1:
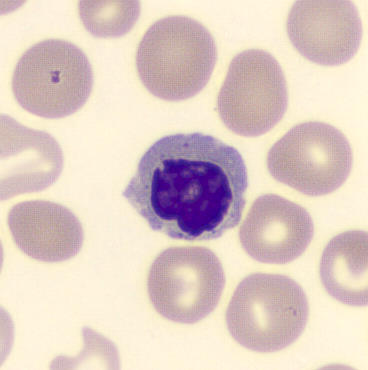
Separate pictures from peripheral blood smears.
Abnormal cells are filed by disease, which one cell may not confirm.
Erythroblast.
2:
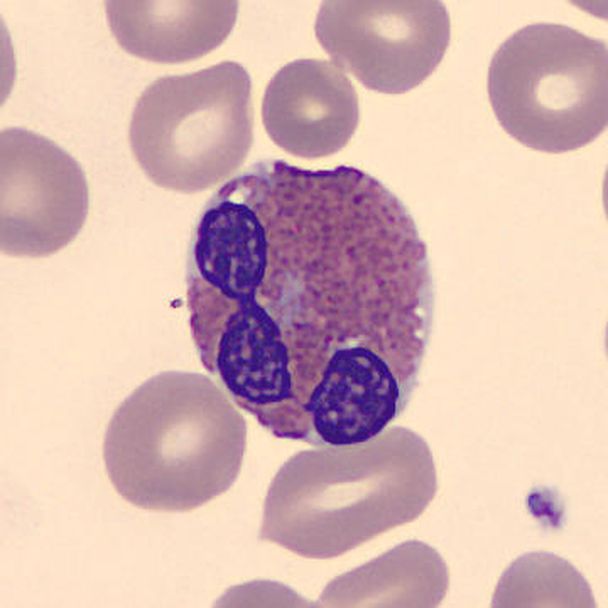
Eosinophil.
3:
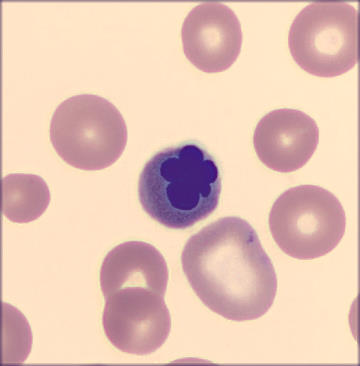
Erythroblast.
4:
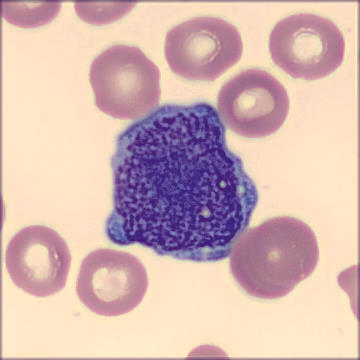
Undifferentiated blast.